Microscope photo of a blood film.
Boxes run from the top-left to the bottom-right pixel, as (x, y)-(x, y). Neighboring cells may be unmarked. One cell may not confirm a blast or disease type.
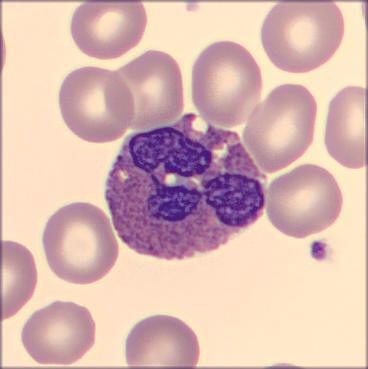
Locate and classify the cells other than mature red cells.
Eosinophil: (103, 113)-(264, 262)